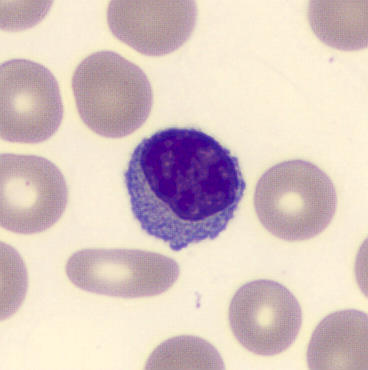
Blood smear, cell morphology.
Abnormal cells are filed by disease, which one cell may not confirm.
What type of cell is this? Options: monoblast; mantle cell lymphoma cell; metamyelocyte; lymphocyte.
This is a lymphocyte.